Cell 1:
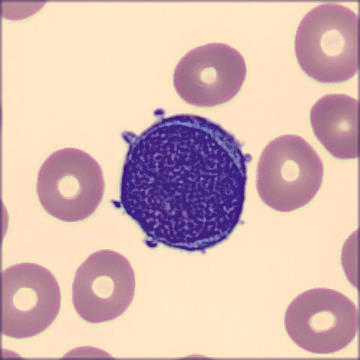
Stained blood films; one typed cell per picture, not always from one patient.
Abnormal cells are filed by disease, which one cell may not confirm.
Acute promyelocytic leukemia (AML-M3) cell.
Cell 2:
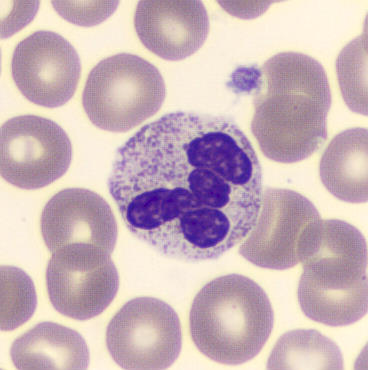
Neutrophil.